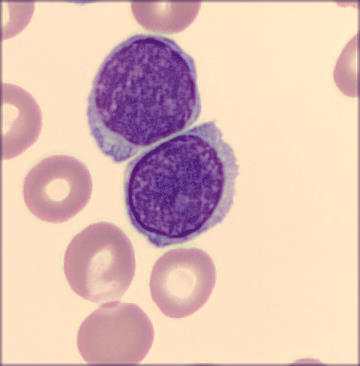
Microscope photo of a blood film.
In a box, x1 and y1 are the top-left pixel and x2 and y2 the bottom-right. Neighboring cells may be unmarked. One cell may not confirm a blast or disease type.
Chronic lymphocytic leukemia cell: x1=85 y1=32 x2=201 y2=163
Chronic lymphocytic leukemia cell: x1=122 y1=122 x2=238 y2=247